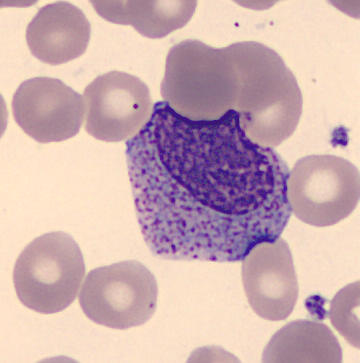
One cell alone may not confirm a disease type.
Peripheral blood smear.
Cell type: promyelocyte.